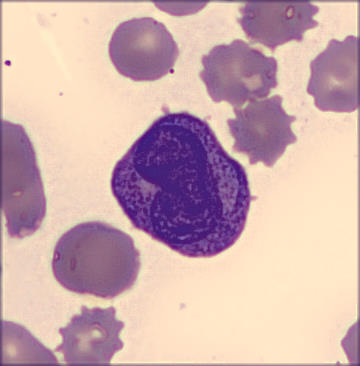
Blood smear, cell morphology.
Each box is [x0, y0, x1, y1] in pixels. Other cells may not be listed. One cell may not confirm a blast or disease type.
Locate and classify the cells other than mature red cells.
Acute promyelocytic leukemia (AML-M3) cell: [109, 110, 253, 260]